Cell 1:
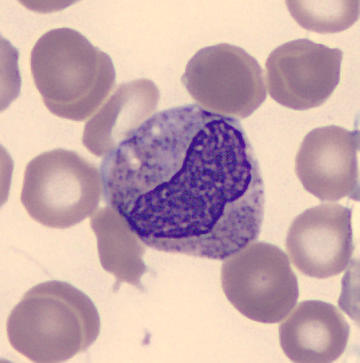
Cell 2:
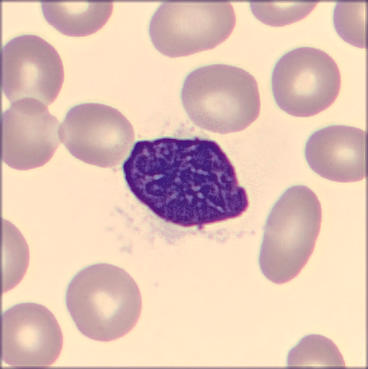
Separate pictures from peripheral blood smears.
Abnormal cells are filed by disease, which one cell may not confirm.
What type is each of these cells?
Cell 1: metamyelocyte
Cell 2: chronic lymphocytic leukemia cell